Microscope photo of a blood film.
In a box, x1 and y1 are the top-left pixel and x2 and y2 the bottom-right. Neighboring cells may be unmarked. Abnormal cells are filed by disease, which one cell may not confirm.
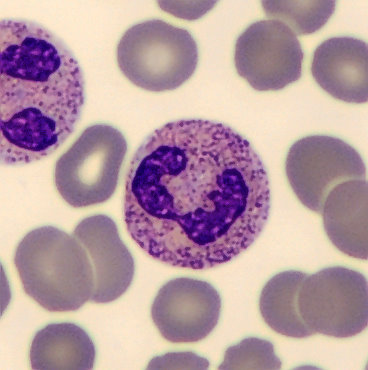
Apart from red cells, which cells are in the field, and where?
Neutrophil: x1=0 y1=15 x2=87 y2=167
Neutrophil: x1=119 y1=116 x2=273 y2=271